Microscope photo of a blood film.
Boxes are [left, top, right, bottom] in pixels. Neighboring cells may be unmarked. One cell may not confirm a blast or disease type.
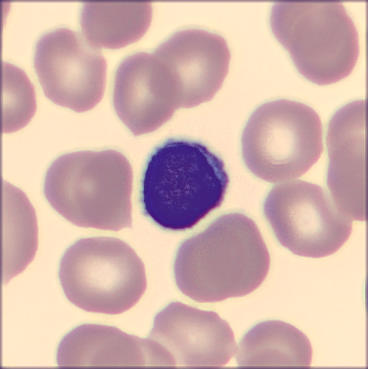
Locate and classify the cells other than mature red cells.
Lymphocyte: [138, 136, 229, 231]